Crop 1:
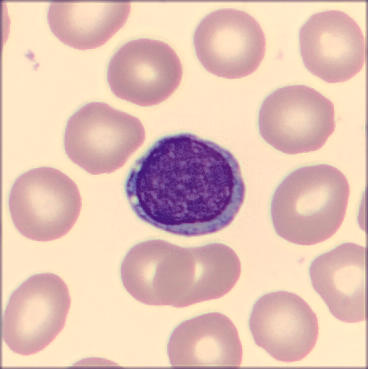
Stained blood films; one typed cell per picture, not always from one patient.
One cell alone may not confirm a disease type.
Lymphocyte.
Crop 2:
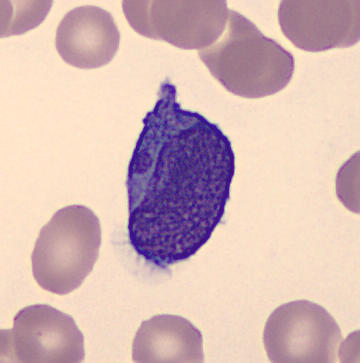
Myeloblast.
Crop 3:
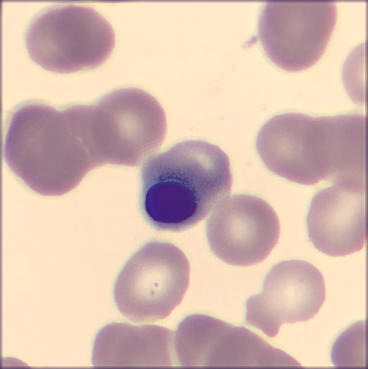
Erythroblast.
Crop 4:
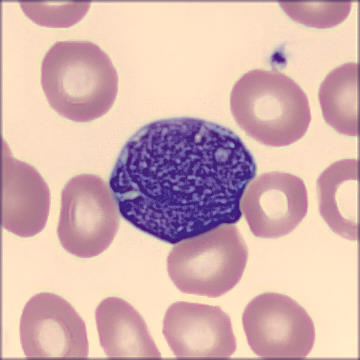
Undifferentiated blast.
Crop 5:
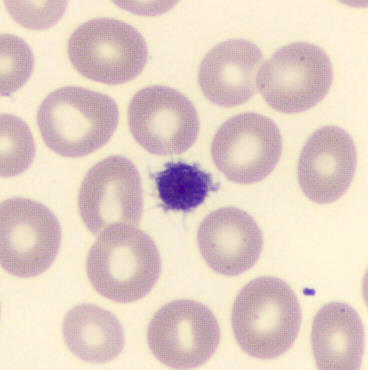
Giant platelet.
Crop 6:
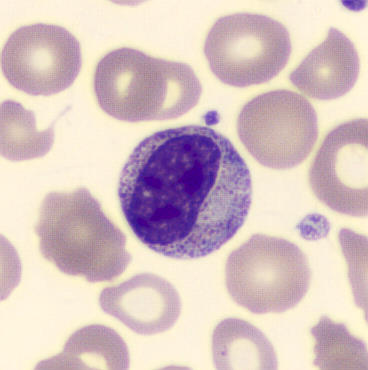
Myelocyte.
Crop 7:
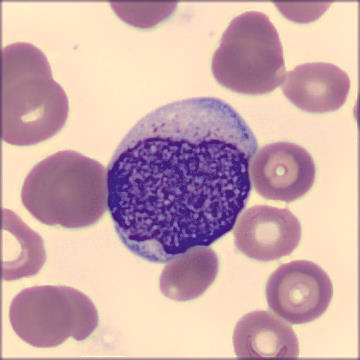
Acute promyelocytic leukemia (AML-M3) cell.
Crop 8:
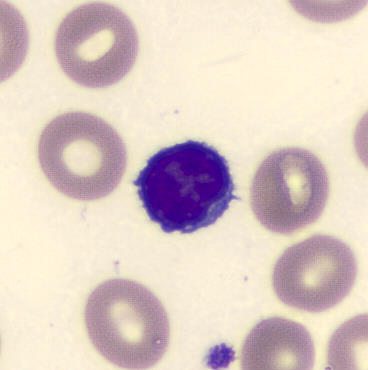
Lymphocyte.